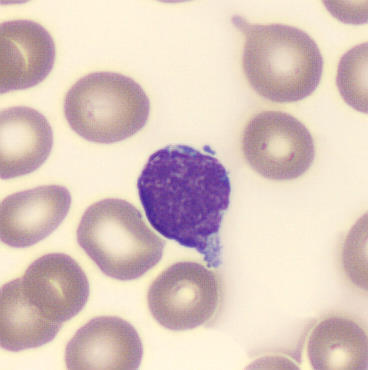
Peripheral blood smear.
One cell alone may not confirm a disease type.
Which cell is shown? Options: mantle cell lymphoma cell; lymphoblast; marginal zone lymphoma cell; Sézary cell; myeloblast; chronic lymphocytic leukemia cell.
This is a lymphoblast.